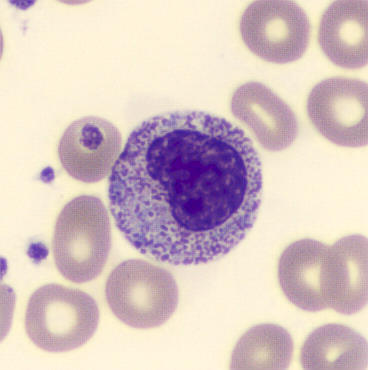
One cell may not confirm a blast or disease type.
Stained blood film.
Myelocyte.